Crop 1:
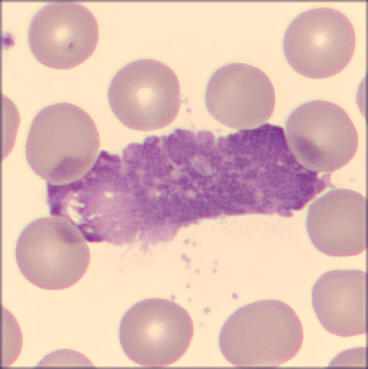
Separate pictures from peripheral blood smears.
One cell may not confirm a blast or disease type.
Lysed cell.
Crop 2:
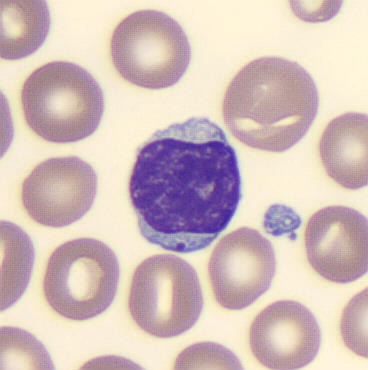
Chronic lymphocytic leukemia cell.
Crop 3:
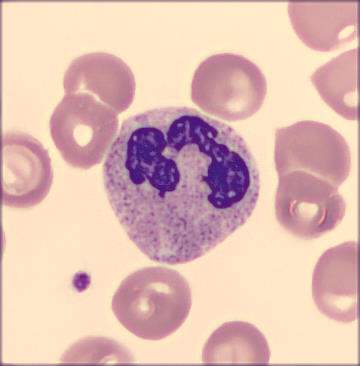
Neutrophil.
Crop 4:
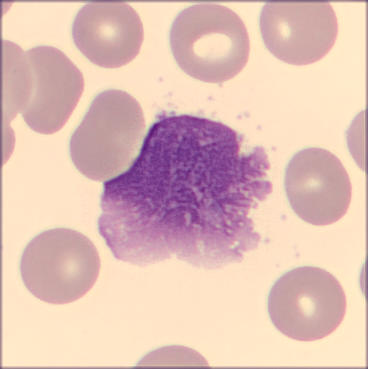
Lysed cell.